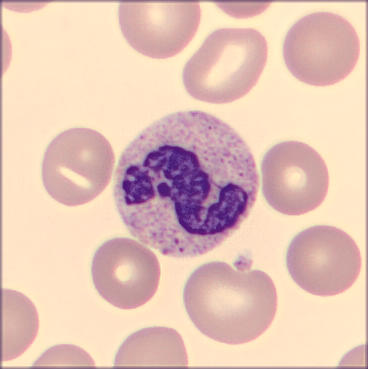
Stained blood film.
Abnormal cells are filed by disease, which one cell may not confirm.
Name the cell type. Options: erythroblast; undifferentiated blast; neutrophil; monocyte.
Neutrophil.